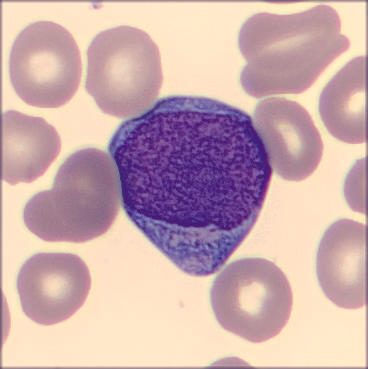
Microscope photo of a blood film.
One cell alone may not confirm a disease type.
This is a myeloblast.